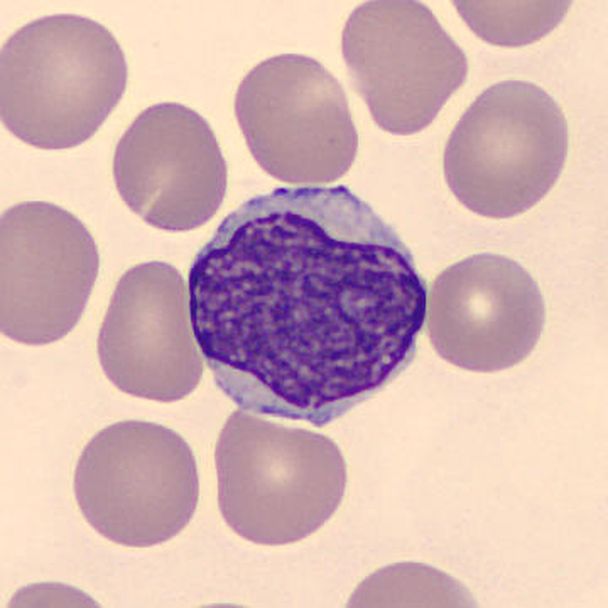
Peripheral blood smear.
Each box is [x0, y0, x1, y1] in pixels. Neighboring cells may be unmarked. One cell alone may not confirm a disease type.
[185, 182, 429, 430]: marginal zone lymphoma cell